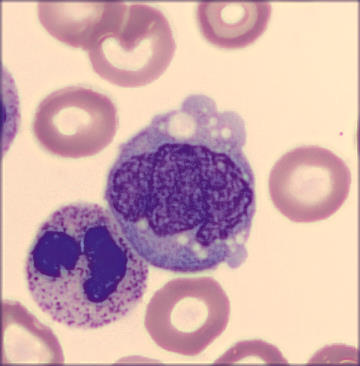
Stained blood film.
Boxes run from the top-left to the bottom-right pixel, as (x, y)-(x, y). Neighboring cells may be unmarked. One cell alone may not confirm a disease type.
Monocyte: (101, 97)-(259, 275)